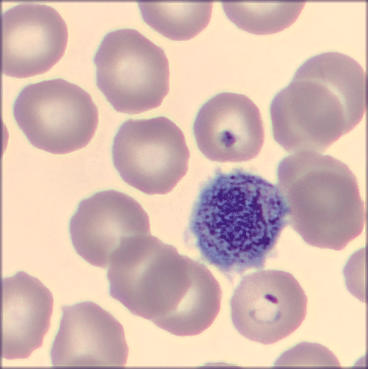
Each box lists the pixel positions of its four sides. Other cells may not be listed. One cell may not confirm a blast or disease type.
Peripheral blood smear.
Giant platelet: left=187, top=167, right=285, bottom=274